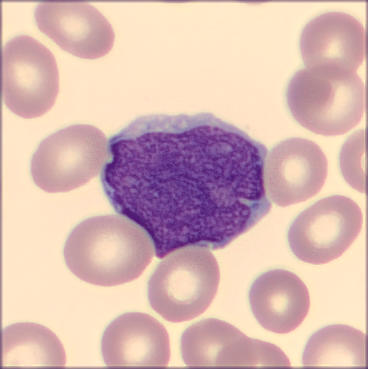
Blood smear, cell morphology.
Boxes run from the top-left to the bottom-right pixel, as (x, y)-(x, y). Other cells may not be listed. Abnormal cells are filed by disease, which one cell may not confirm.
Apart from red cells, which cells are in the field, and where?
Lymphoblast: (100, 108)-(272, 259)